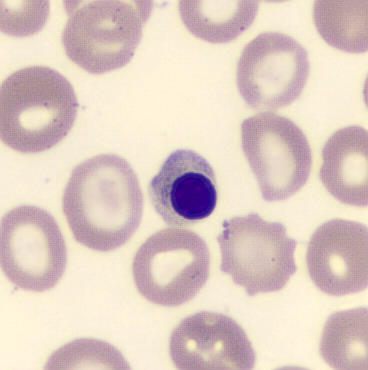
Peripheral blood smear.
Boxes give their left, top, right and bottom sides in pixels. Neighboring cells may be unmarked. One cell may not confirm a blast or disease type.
left=148, top=148, right=222, bottom=225: erythroblast